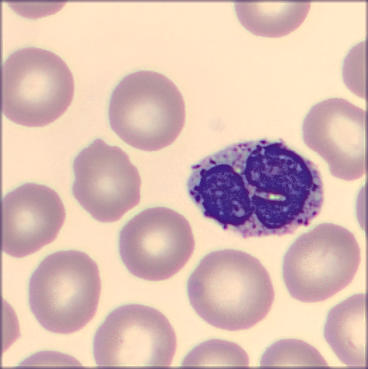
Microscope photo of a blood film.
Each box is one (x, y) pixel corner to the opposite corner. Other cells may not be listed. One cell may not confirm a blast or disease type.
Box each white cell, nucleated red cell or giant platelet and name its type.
Basophil: (185, 137) to (324, 241)